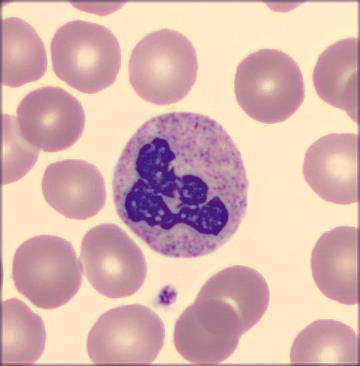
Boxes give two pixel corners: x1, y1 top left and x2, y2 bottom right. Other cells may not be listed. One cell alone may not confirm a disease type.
Peripheral blood smear.
x1=110 y1=110 x2=250 y2=261: neutrophil